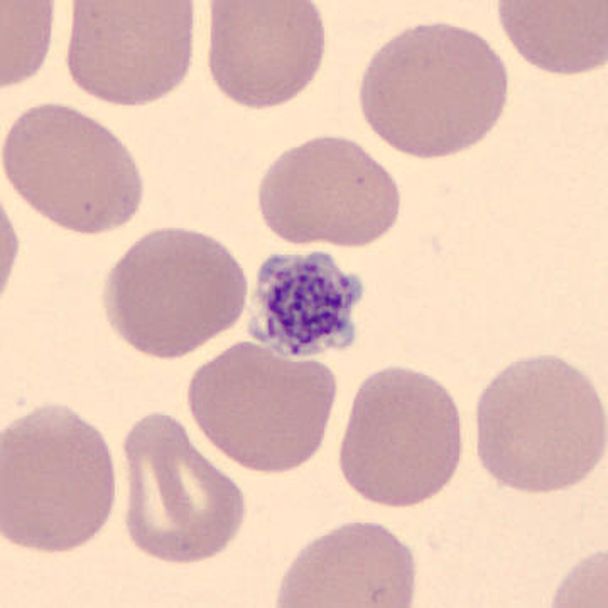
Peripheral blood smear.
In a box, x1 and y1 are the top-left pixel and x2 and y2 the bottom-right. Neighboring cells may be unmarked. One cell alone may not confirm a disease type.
x1=246 y1=251 x2=369 y2=357: giant platelet